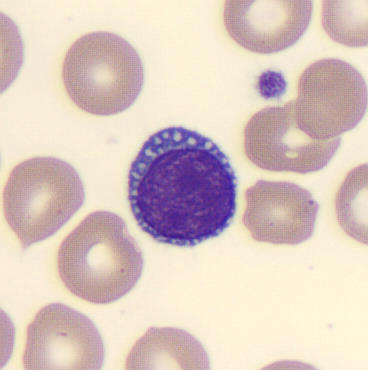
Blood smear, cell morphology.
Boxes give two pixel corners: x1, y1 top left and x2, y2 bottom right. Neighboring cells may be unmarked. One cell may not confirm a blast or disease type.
x1=125 y1=123 x2=239 y2=250: marginal zone lymphoma cell